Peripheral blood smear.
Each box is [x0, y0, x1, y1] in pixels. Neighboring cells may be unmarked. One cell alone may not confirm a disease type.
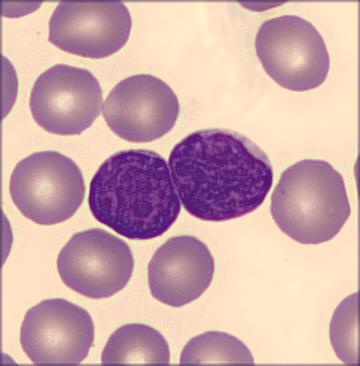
[86, 147, 180, 239]: follicular lymphoma cell
[166, 126, 274, 220]: follicular lymphoma cell